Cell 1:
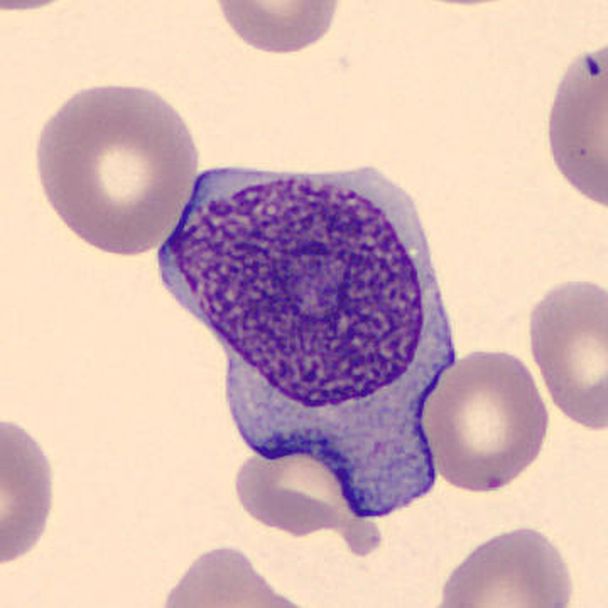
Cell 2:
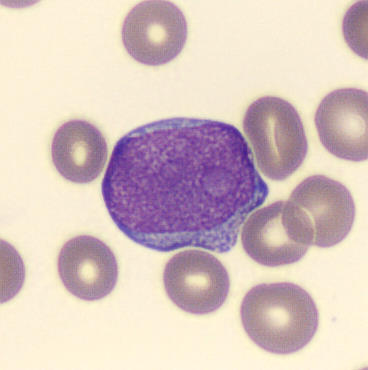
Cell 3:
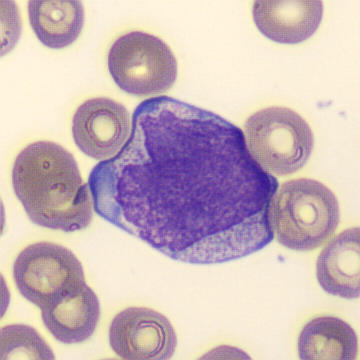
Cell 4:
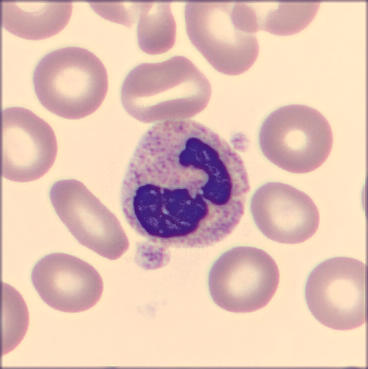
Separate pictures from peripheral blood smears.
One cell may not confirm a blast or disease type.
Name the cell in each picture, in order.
Cell 1: myeloblast
Cell 2: undifferentiated blast
Cell 3: acute promyelocytic leukemia (AML-M3) cell
Cell 4: neutrophil